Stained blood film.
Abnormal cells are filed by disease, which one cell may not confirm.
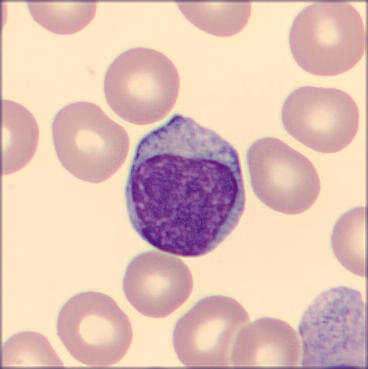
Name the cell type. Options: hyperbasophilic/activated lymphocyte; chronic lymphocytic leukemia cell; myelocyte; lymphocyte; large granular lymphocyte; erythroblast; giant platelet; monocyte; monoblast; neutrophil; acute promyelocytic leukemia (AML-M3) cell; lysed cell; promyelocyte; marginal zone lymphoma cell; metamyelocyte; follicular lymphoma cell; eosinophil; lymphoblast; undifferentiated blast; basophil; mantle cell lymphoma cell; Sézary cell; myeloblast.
The cell is a lymphocyte.